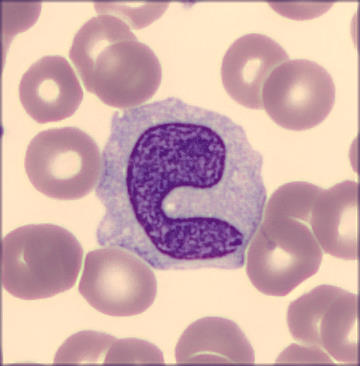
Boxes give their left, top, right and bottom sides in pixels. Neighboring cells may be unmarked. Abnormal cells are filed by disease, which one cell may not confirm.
Microscope photo of a blood film.
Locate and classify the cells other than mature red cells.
Monocyte: left=92, top=96, right=266, bottom=273